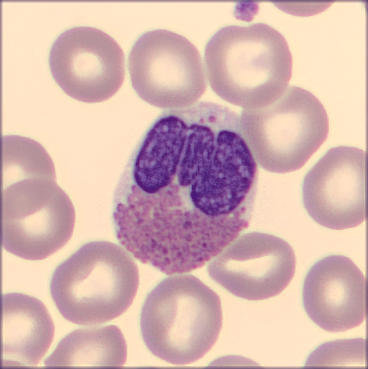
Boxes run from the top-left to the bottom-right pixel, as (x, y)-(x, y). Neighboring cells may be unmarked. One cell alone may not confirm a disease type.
Stained blood film.
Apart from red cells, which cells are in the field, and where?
Eosinophil: (110, 101)-(259, 275)